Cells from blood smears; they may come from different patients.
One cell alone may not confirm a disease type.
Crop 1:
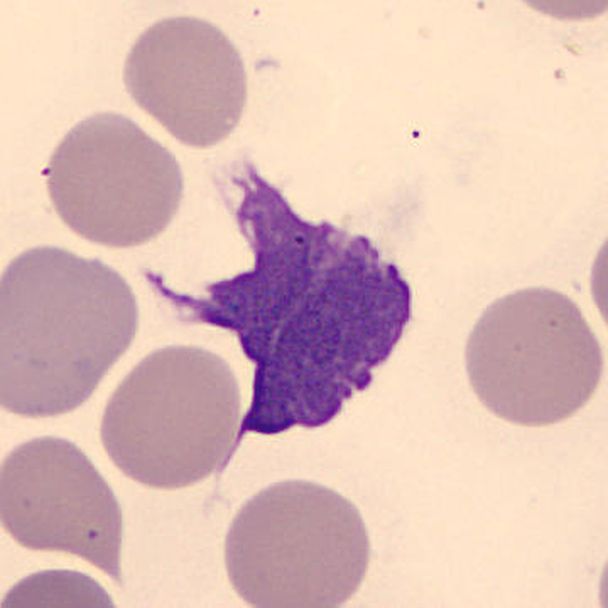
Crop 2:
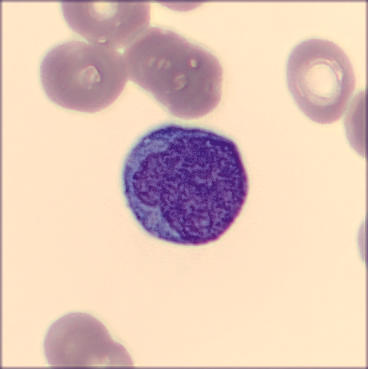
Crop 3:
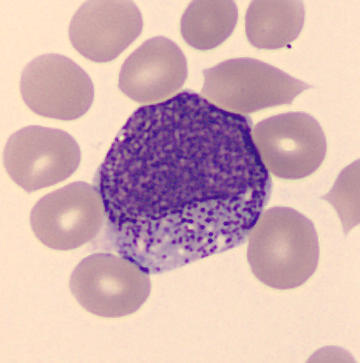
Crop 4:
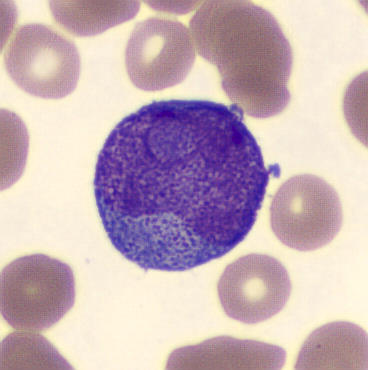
Crop 1: lysed cell
Crop 2: myeloblast
Crop 3: promyelocyte
Crop 4: monoblast